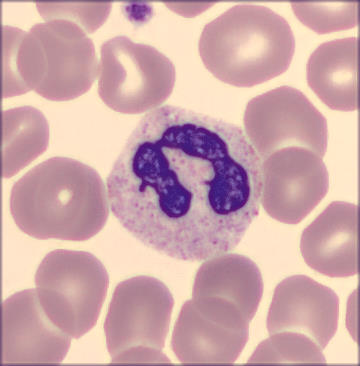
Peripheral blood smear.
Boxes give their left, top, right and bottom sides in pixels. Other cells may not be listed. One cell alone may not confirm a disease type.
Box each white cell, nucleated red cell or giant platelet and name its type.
Neutrophil: left=106, top=105, right=262, bottom=262